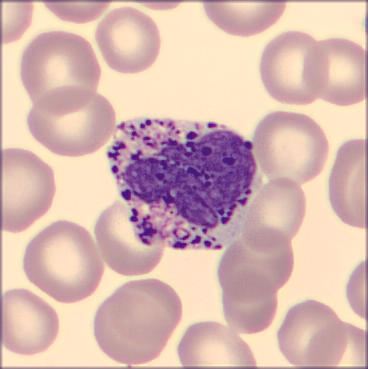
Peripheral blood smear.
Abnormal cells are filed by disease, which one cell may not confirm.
This is a basophil.